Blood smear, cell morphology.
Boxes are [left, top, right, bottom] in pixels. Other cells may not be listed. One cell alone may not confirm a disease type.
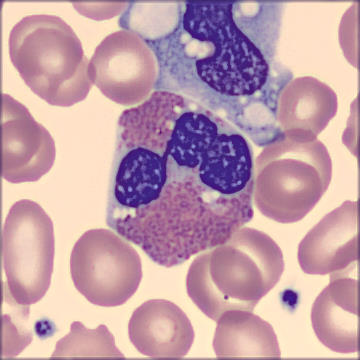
[105, 86, 256, 268]: eosinophil
[139, 0, 293, 79]: monocyte